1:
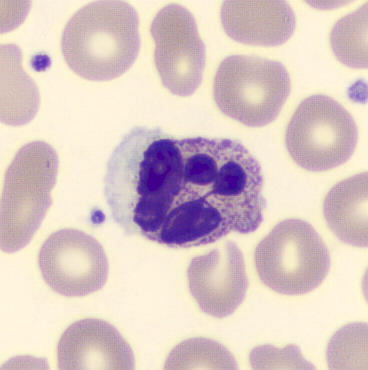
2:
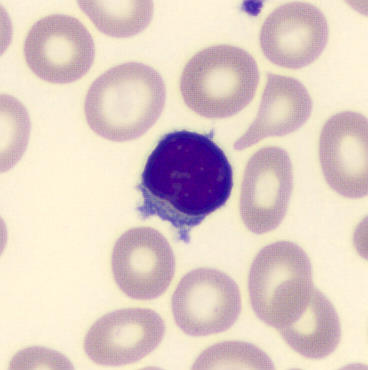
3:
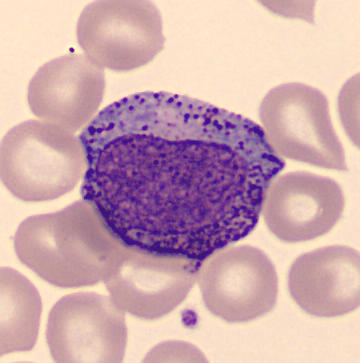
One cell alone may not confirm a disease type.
Stained blood films; one typed cell per picture, not always from one patient.
1: neutrophil
2: lymphocyte
3: promyelocyte